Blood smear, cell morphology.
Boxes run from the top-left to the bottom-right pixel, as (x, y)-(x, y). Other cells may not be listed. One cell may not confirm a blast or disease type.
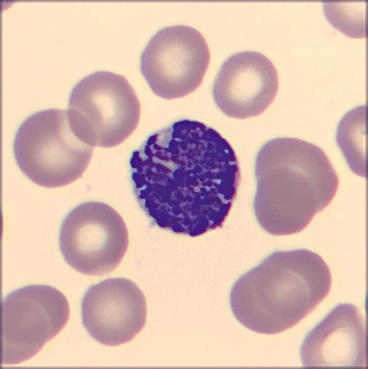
Basophil: (127, 116)-(241, 238)